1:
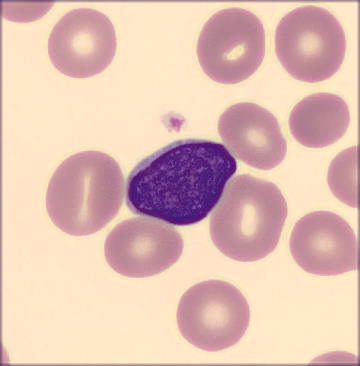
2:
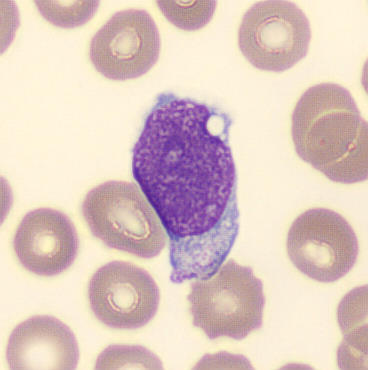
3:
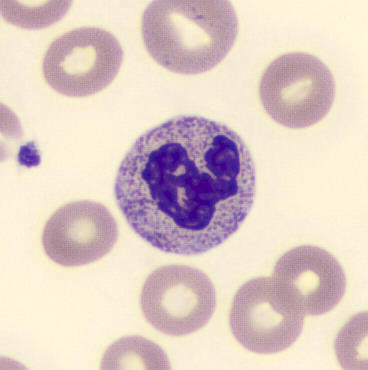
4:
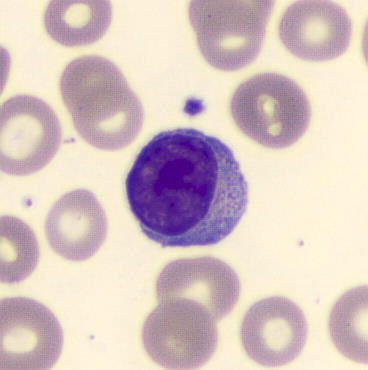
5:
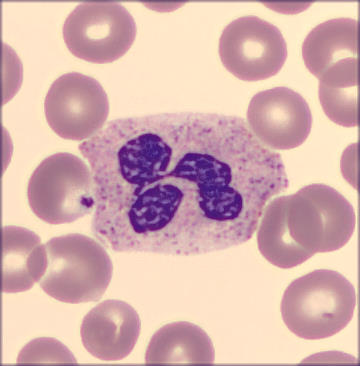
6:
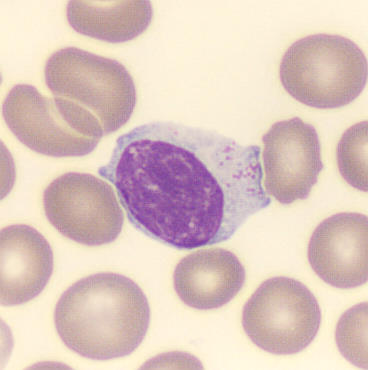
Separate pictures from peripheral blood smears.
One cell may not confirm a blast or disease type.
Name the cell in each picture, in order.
1: follicular lymphoma cell
2: myeloblast
3: neutrophil
4: lymphocyte
5: neutrophil
6: large granular lymphocyte